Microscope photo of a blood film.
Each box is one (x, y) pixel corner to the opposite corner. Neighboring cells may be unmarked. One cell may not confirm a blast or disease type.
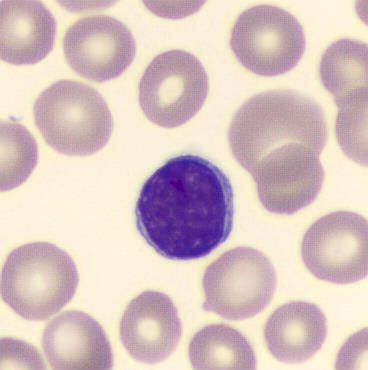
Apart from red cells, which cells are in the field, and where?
Marginal zone lymphoma cell: (132, 150) to (237, 261)